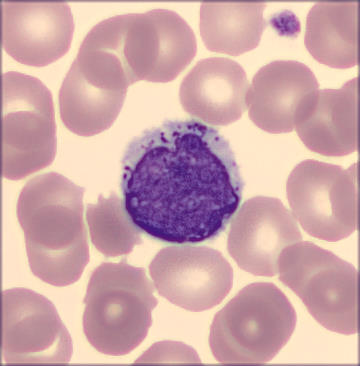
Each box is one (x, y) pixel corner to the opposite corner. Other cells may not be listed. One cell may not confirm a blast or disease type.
Stained blood film.
Large granular lymphocyte: (119, 118) to (244, 244)